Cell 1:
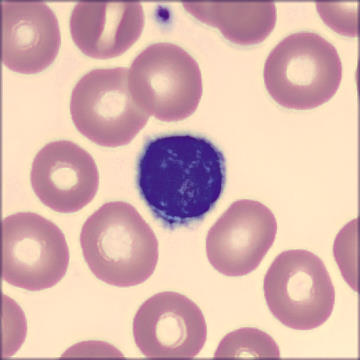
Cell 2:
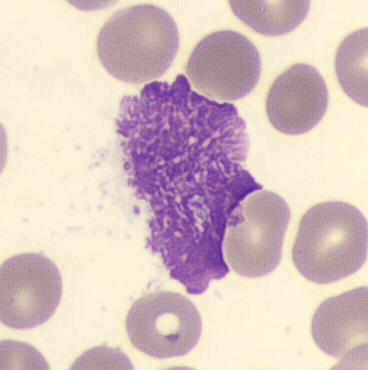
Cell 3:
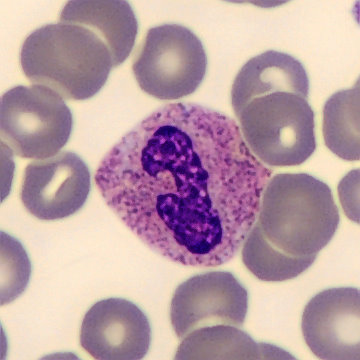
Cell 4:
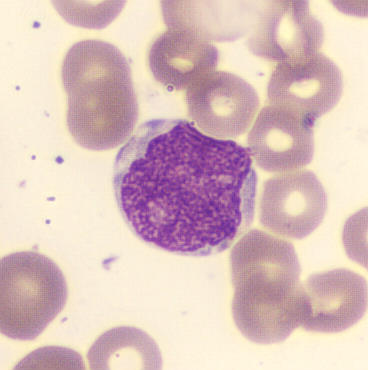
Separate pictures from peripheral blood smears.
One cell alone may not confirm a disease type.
Cell 1: chronic lymphocytic leukemia cell
Cell 2: lysed cell
Cell 3: neutrophil
Cell 4: myeloblast or monoblast (labeled differently on repeated readings)